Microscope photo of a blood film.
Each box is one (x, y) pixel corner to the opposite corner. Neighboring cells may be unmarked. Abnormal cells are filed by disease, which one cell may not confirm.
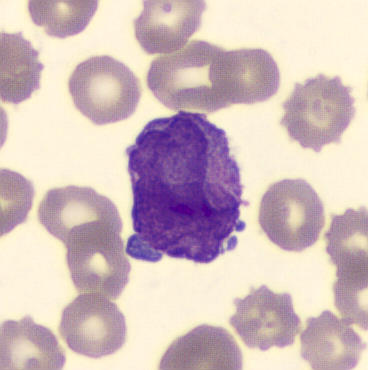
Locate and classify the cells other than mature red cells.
Acute promyelocytic leukemia (AML-M3) cell: (124, 110) to (247, 266)